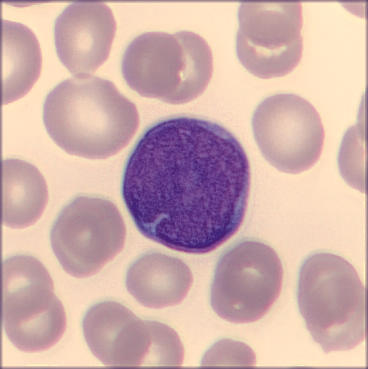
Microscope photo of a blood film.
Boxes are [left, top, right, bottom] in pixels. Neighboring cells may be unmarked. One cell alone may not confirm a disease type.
Lymphoblast: [119, 114, 254, 256]